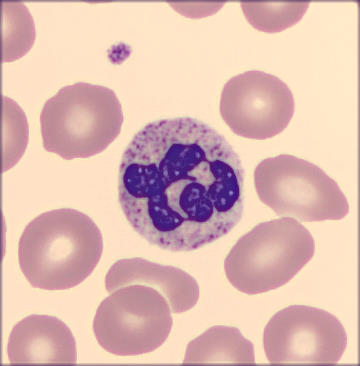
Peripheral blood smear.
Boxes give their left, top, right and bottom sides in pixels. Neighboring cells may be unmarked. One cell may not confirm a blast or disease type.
left=117, top=115, right=246, bottom=254: neutrophil